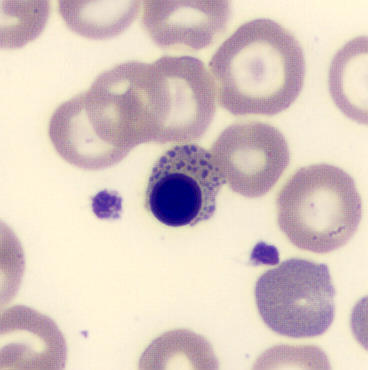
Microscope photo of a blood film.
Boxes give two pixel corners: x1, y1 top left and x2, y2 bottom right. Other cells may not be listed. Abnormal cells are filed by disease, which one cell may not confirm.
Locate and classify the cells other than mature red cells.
Erythroblast: x1=143 y1=144 x2=224 y2=228